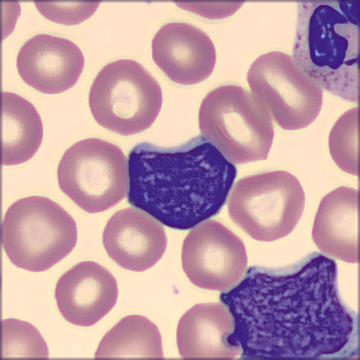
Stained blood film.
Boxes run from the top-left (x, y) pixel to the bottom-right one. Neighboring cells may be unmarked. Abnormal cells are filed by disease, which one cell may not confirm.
Chronic lymphocytic leukemia cell: (125, 133) to (237, 230)
Chronic lymphocytic leukemia cell: (220, 250) to (358, 359)